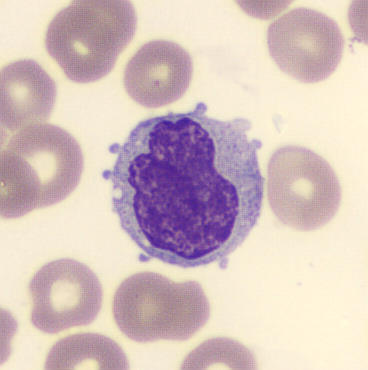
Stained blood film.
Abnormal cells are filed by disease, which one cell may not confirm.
The cell is a monocyte.